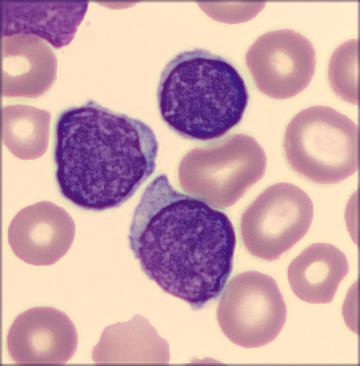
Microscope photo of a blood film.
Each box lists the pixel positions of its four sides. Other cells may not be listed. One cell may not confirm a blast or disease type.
3 cells are marked: chronic lymphocytic leukemia cell (3).
Chronic lymphocytic leukemia cell: left=51, top=99, right=157, bottom=211
Chronic lymphocytic leukemia cell: left=126, top=174, right=237, bottom=307
Chronic lymphocytic leukemia cell: left=156, top=46, right=247, bottom=141